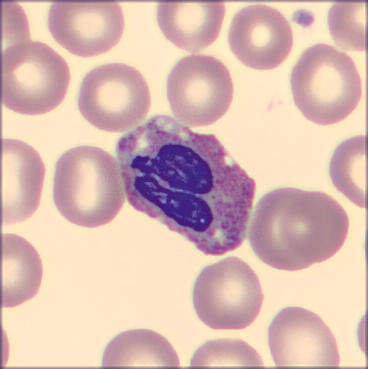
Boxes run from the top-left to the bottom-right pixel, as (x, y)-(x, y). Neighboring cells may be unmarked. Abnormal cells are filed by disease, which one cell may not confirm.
Stained blood film.
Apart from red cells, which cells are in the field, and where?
Eosinophil: (112, 114)-(254, 258)